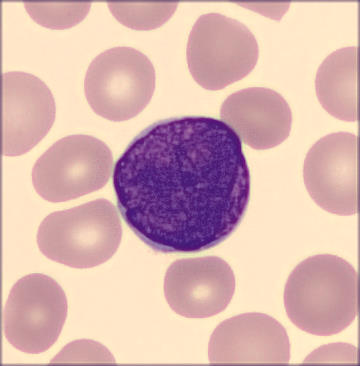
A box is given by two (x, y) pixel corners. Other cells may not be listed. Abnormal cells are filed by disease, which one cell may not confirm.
Microscope photo of a blood film.
Sézary cell: (111, 114)-(252, 257)